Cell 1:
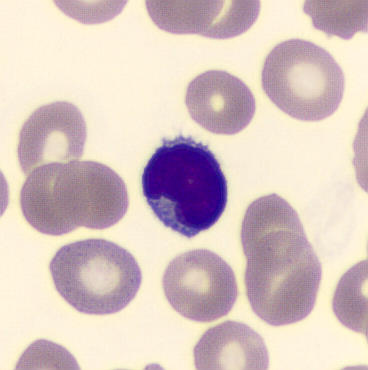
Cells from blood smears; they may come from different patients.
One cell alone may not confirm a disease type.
Lymphocyte.
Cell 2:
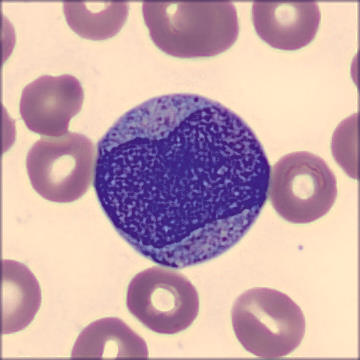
Acute promyelocytic leukemia (AML-M3) cell.